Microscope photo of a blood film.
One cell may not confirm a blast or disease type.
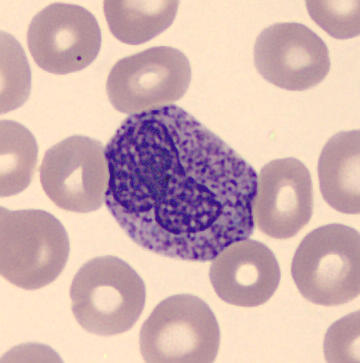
Classified as a myelocyte.